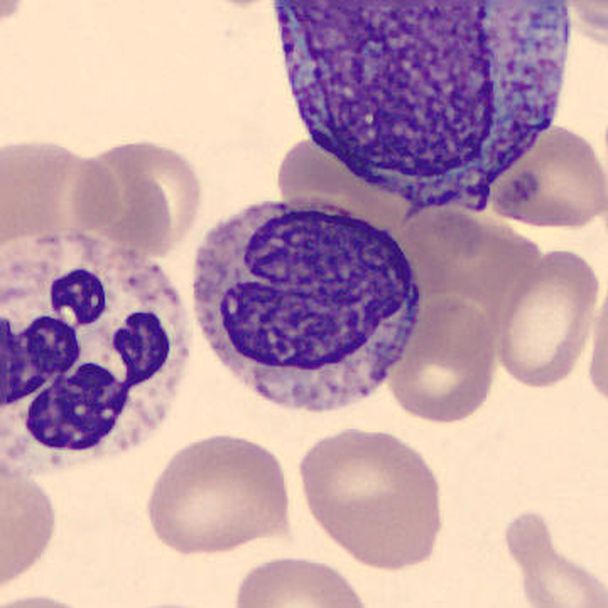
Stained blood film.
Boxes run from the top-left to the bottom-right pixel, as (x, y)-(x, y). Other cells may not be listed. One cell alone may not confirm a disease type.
3 cells are marked: neutrophil (1), metamyelocyte (1) and myeloblast (1).
Neutrophil: (3, 226)-(190, 478)
Metamyelocyte: (188, 216)-(388, 392)
Myeloblast: (264, 0)-(528, 200)